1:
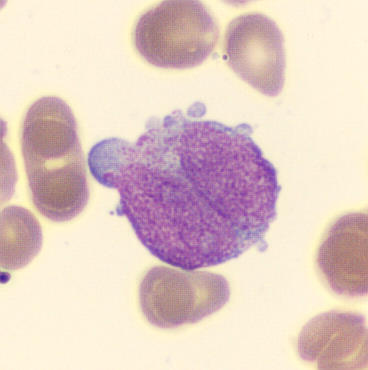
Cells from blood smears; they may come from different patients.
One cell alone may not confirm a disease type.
Acute promyelocytic leukemia (AML-M3) cell.
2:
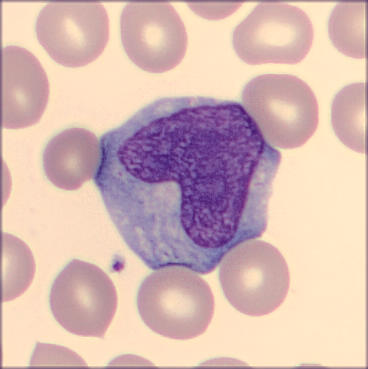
Hyperbasophilic/activated lymphocyte.
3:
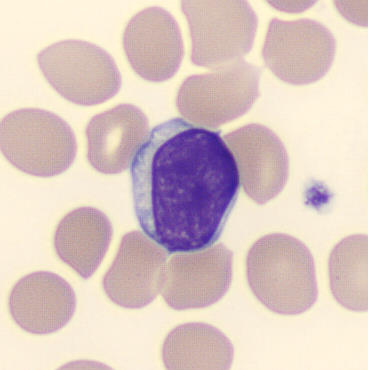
Lymphocyte.
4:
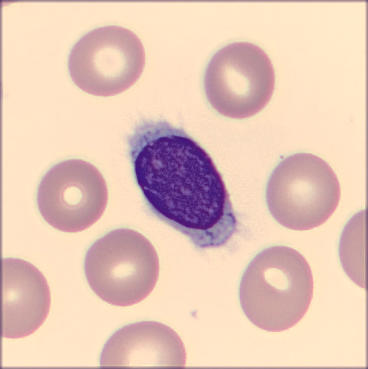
Marginal zone lymphoma cell.